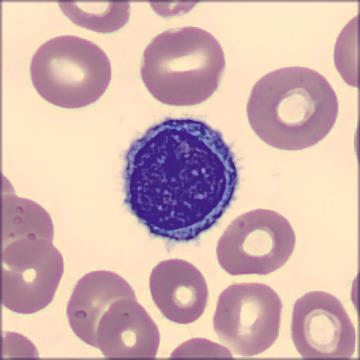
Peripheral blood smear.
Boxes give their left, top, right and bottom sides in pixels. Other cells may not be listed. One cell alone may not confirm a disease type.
Lymphocyte: left=120, top=115, right=241, bottom=242